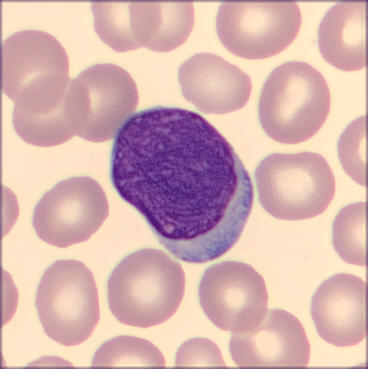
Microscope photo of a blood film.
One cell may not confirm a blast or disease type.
The cell is a Sézary cell.